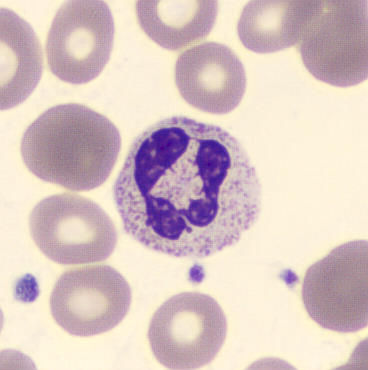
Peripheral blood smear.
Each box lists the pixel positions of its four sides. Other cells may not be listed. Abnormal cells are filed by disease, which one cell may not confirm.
Neutrophil: left=112, top=115, right=262, bottom=262